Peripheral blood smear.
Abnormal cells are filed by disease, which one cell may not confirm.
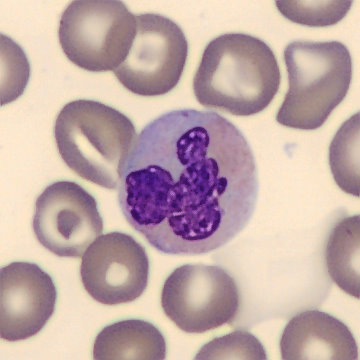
Cell type: neutrophil.